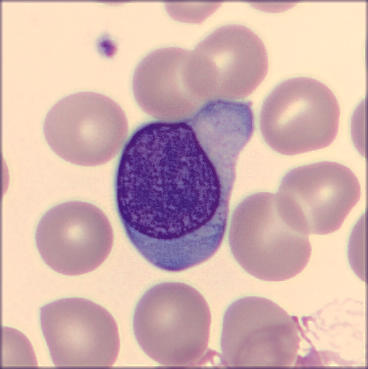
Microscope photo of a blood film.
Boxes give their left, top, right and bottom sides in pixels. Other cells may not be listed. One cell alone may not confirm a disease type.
left=110, top=105, right=247, bottom=273: hyperbasophilic/activated lymphocyte